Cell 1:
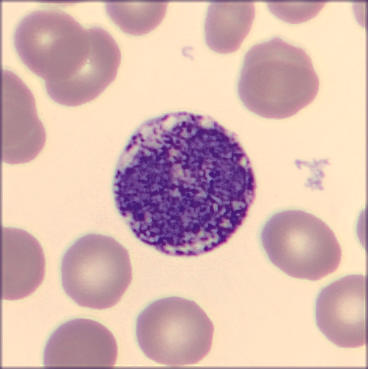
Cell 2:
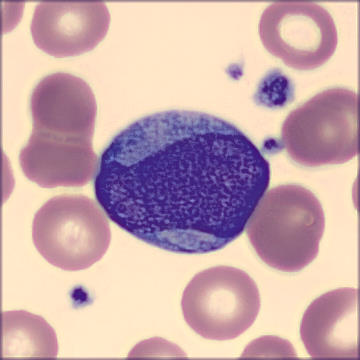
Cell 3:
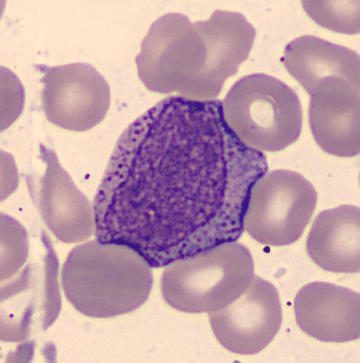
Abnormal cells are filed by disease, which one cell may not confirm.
Separate pictures from peripheral blood smears.
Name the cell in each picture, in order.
Cell 1: basophil
Cell 2: myeloblast
Cell 3: promyelocyte